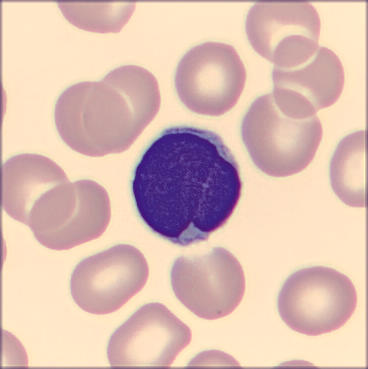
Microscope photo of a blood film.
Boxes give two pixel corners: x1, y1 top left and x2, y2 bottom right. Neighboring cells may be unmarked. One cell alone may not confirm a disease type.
x1=129 y1=123 x2=242 y2=247: Sézary cell